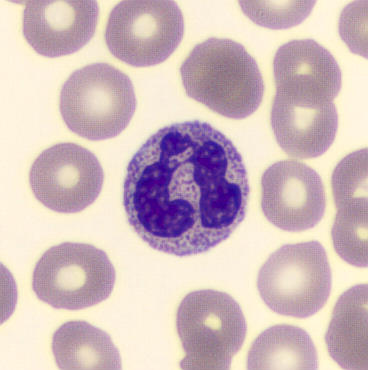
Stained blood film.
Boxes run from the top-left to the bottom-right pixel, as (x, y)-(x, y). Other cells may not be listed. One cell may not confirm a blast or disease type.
(120, 118)-(254, 260): neutrophil